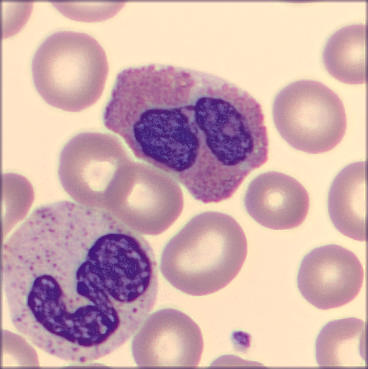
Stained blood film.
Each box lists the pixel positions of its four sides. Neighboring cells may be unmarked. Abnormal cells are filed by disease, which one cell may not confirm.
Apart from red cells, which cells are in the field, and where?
Neutrophil: left=0, top=176, right=178, bottom=335
Eosinophil: left=102, top=62, right=268, bottom=204